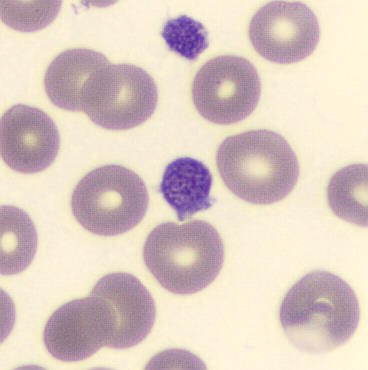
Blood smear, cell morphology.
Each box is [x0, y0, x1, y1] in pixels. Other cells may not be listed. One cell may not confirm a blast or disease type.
Giant platelet: [140, 10, 222, 56]
Giant platelet: [159, 156, 216, 220]